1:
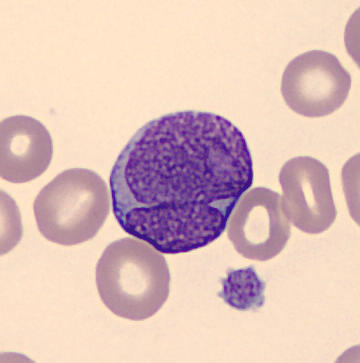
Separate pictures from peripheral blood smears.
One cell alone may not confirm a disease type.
Myeloblast.
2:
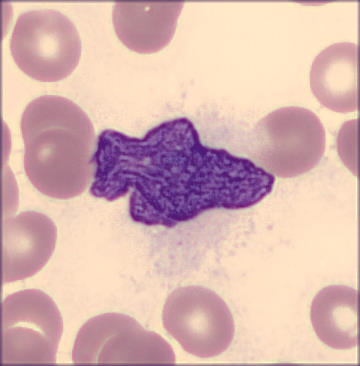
Lysed cell.
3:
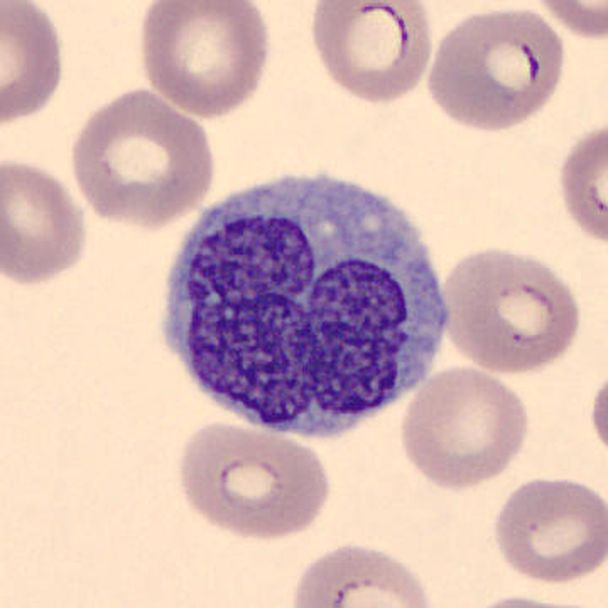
Monocyte.
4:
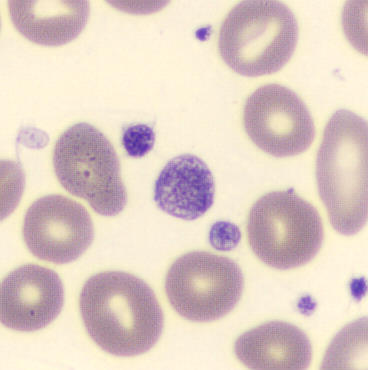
Giant platelet.
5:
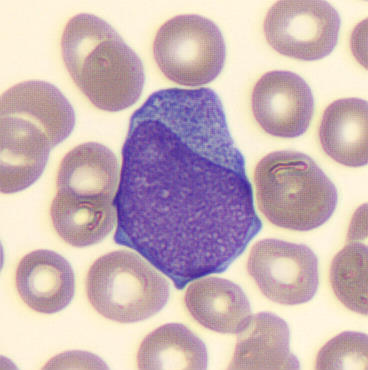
Myeloblast.
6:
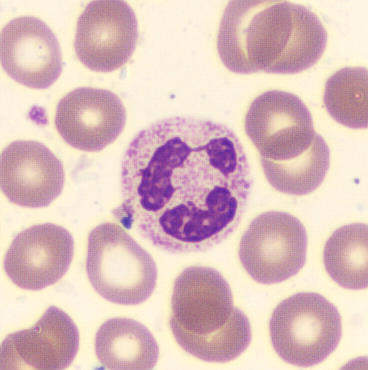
Neutrophil.
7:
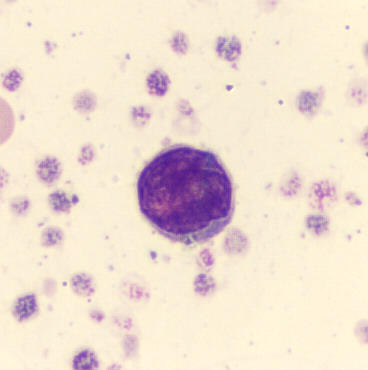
Sézary cell.
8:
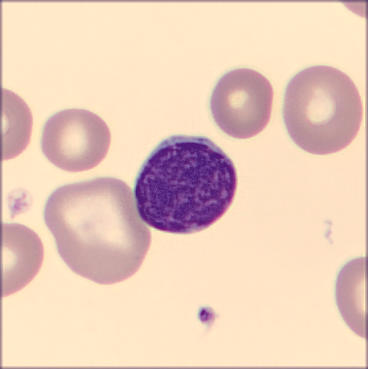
Lymphoblast.